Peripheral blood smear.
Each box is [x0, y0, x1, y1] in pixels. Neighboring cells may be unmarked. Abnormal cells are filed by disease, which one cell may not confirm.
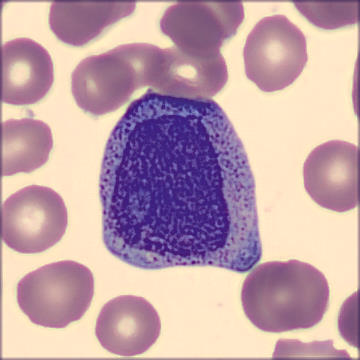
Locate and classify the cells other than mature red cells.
Acute promyelocytic leukemia (AML-M3) cell: [94, 89, 260, 274]